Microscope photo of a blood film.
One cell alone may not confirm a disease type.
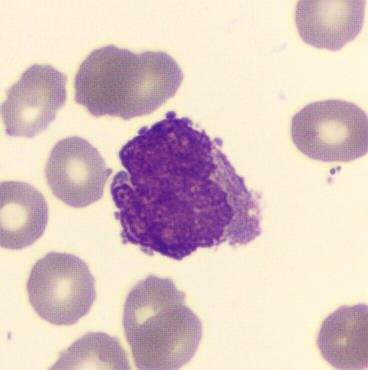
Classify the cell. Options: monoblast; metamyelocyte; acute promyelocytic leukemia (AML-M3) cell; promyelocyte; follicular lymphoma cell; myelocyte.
This is an acute promyelocytic leukemia (AML-M3) cell.